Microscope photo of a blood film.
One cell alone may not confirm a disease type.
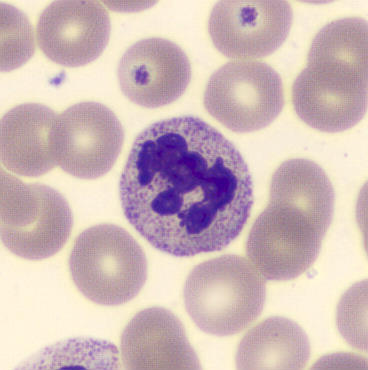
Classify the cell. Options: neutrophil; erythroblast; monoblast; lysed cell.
The cell is a neutrophil.